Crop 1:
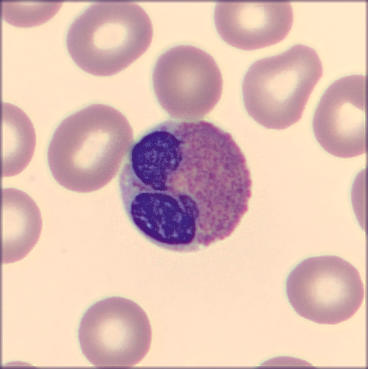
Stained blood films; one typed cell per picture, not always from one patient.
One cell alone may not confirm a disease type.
Eosinophil.
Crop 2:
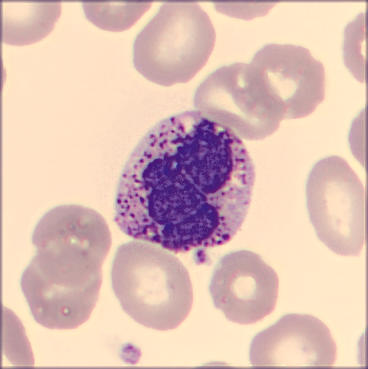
Basophil.
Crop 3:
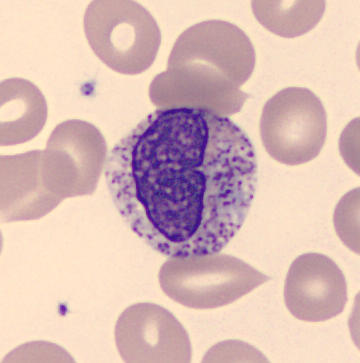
Metamyelocyte.